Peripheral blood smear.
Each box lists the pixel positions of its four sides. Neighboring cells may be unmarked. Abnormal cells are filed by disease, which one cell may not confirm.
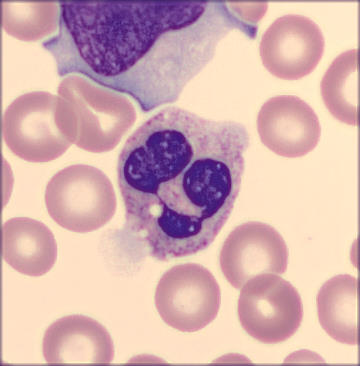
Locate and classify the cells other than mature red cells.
Hyperbasophilic/activated lymphocyte: left=34, top=0, right=271, bottom=109
Neutrophil: left=116, top=104, right=248, bottom=261